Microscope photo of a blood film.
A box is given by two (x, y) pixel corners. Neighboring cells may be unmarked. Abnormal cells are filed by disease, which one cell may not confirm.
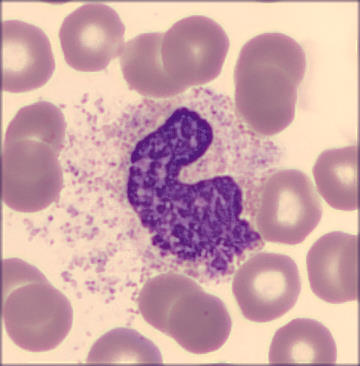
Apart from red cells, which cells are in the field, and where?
Lysed cell: (118, 86)-(274, 285)